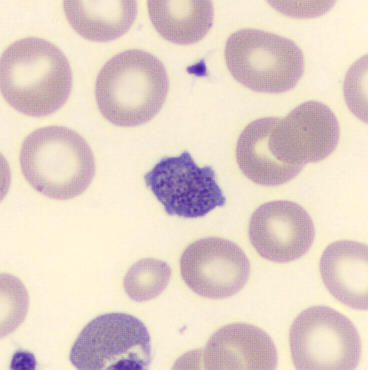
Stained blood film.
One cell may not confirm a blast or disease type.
Giant platelet.